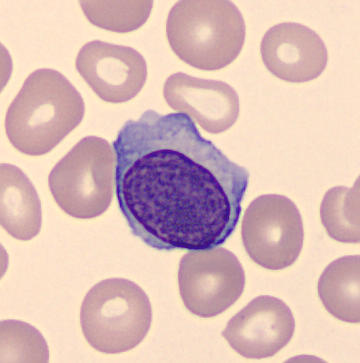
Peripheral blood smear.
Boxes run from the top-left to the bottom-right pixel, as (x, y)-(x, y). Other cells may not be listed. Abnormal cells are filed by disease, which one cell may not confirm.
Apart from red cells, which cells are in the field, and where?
Hyperbasophilic/activated lymphocyte: (111, 107)-(247, 255)